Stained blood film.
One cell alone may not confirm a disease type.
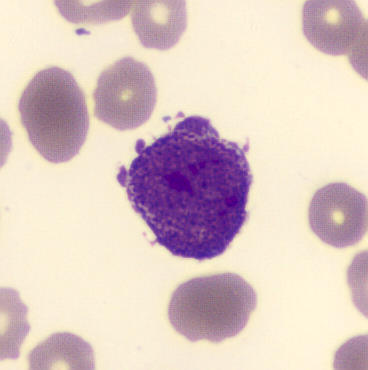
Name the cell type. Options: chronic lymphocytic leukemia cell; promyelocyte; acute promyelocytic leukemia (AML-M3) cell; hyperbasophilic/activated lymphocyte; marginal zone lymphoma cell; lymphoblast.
This is an acute promyelocytic leukemia (AML-M3) cell.